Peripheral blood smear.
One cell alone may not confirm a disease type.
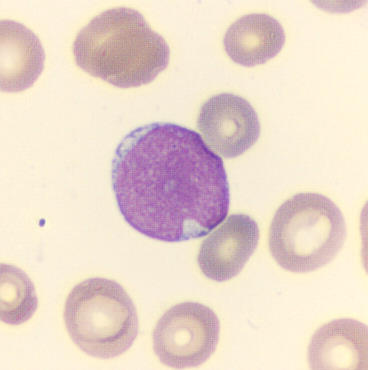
The cell is a lymphoblast.